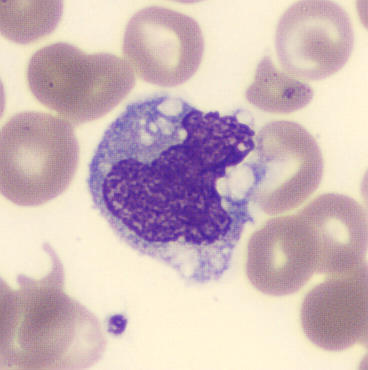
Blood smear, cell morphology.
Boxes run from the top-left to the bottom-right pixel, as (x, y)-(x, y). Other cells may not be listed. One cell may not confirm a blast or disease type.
Monocyte: (86, 89)-(259, 288)